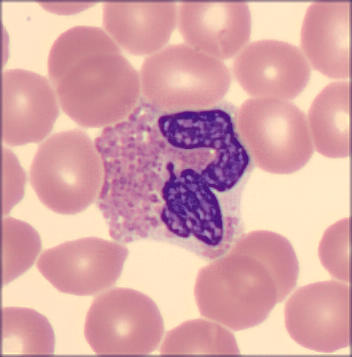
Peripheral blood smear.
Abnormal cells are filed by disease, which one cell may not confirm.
Eosinophil.